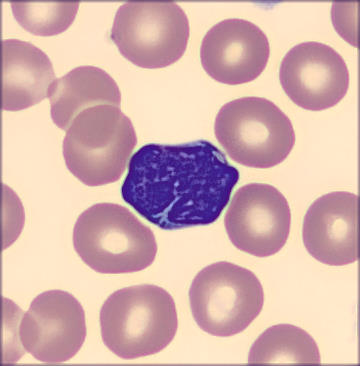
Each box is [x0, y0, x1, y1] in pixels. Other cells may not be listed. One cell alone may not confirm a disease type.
Stained blood film.
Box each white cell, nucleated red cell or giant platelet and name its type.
Follicular lymphoma cell: [121, 137, 239, 230]